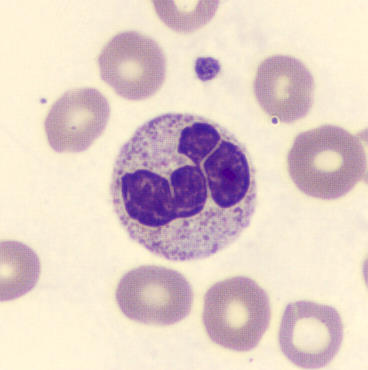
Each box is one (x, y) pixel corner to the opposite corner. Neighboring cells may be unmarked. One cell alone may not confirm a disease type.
Stained blood film.
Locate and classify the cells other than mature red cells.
Neutrophil: (108, 110) to (260, 263)